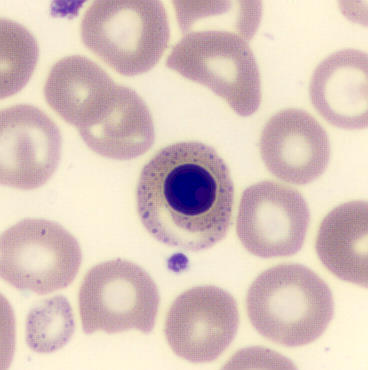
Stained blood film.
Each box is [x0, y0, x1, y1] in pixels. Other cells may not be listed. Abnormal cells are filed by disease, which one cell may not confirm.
Erythroblast: [135, 139, 235, 251]